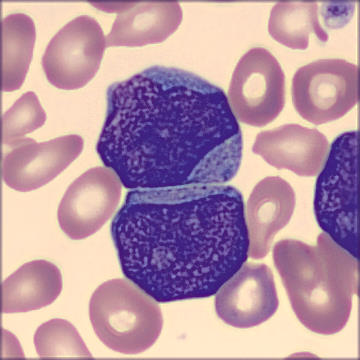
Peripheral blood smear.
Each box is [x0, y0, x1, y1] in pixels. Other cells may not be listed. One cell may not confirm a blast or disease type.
Undifferentiated blast: [95, 62, 245, 205]
Undifferentiated blast: [108, 183, 250, 303]